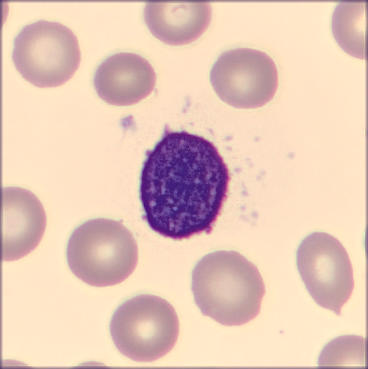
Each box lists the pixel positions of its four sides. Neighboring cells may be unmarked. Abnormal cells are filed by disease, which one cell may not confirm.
Peripheral blood smear.
Chronic lymphocytic leukemia cell: left=137, top=127, right=229, bottom=240